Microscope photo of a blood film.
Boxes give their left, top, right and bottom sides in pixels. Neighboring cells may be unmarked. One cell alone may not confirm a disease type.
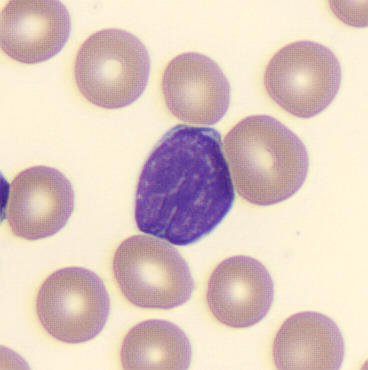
left=132, top=121, right=237, bottom=247: chronic lymphocytic leukemia cell